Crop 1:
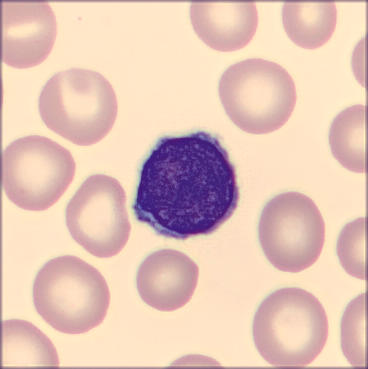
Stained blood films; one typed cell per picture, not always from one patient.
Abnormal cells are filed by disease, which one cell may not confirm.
Lymphocyte.
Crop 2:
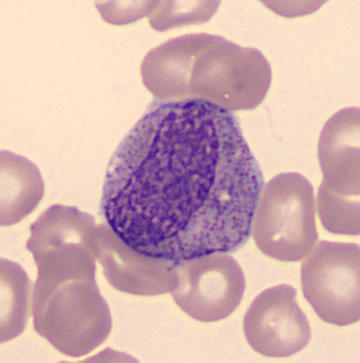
Myelocyte.
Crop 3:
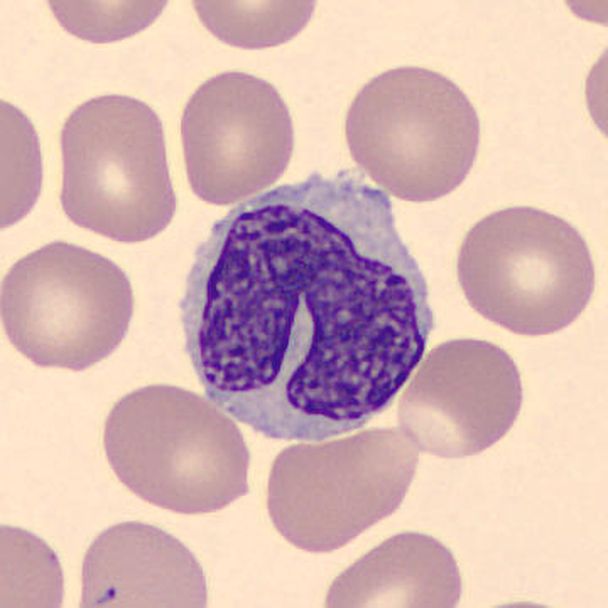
Monocyte.
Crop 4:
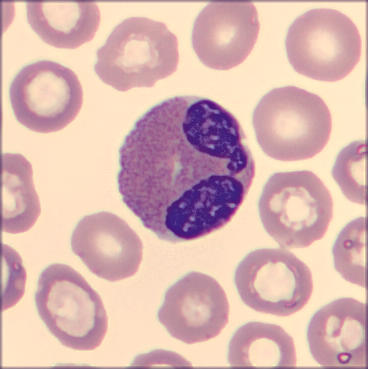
Eosinophil.
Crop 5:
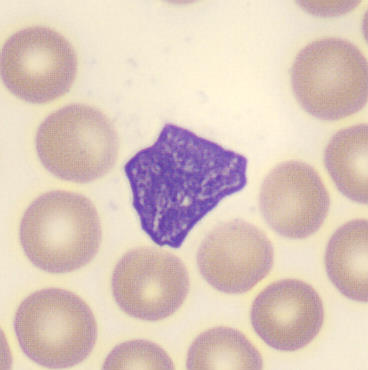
Lysed cell.
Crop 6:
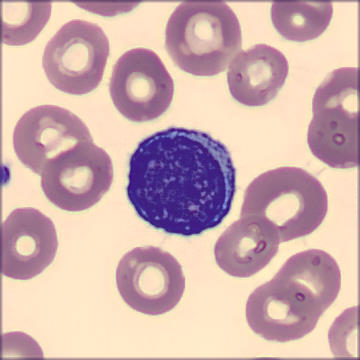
Lymphocyte.